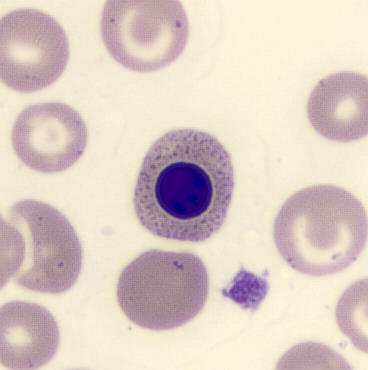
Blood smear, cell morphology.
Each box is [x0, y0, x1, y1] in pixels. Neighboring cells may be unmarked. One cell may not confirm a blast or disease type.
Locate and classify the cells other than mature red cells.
Erythroblast: [133, 126, 236, 242]